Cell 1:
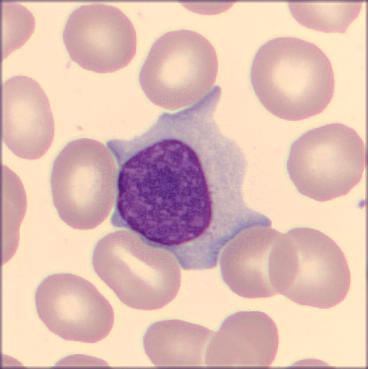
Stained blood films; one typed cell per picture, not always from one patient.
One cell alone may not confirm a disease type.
Hyperbasophilic/activated lymphocyte.
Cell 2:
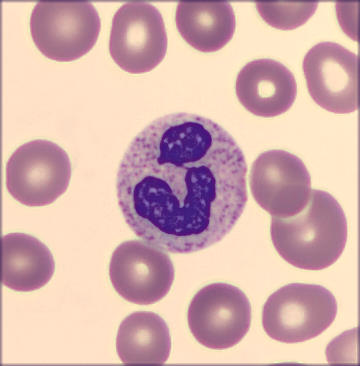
Neutrophil.